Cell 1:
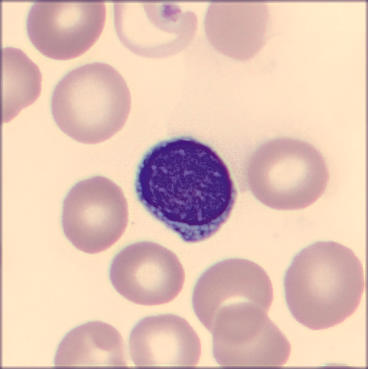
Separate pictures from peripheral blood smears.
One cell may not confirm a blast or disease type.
Lymphocyte.
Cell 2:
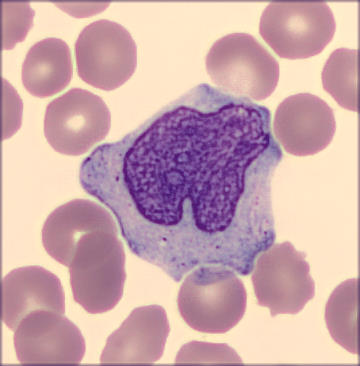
Monocyte.
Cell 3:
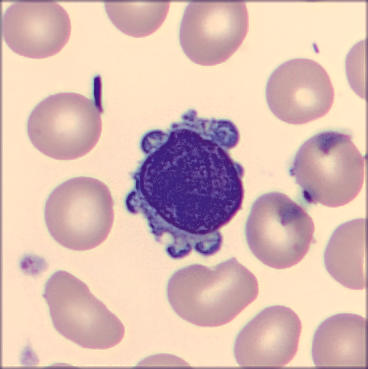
Sézary cell.